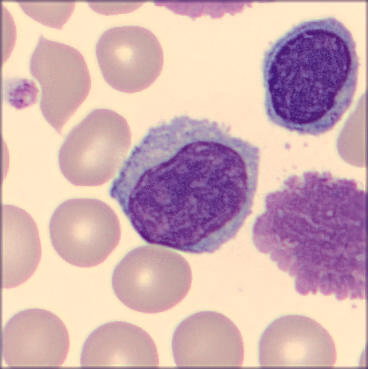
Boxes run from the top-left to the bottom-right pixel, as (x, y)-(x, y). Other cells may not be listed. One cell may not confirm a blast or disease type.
Stained blood film.
Chronic lymphocytic leukemia cell: (110, 115)-(260, 258)
Lysed cell: (253, 167)-(368, 309)
Chronic lymphocytic leukemia cell: (260, 15)-(359, 136)
3 cells are marked: chronic lymphocytic leukemia cell (2) and lysed cell (1).